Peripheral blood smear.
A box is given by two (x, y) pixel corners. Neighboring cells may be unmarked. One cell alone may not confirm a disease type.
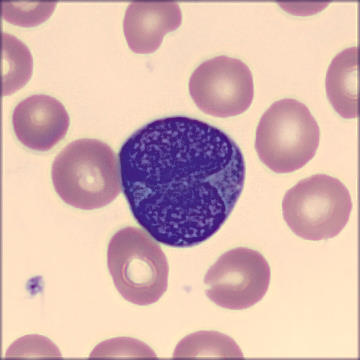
(117, 113)-(249, 250): acute promyelocytic leukemia (AML-M3) cell